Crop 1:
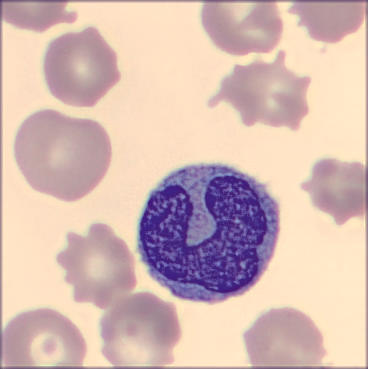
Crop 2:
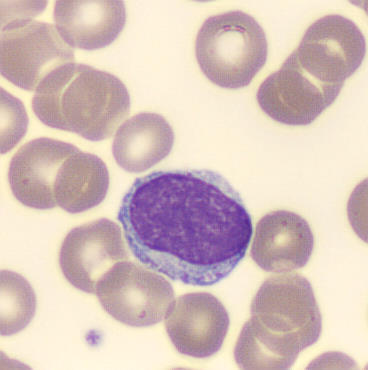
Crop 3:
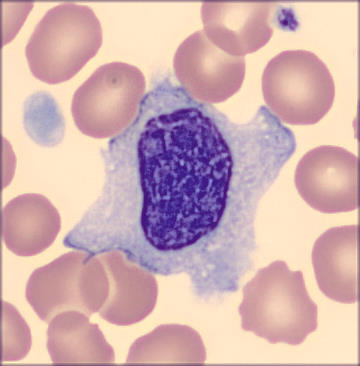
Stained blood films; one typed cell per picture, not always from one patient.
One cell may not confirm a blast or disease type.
Crop 1: monocyte
Crop 2: large granular lymphocyte
Crop 3: marginal zone lymphoma cell